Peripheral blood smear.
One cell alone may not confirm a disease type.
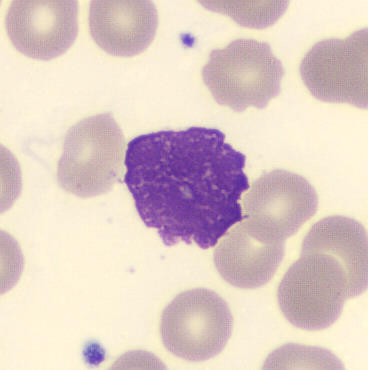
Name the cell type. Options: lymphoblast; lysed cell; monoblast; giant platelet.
This is a lysed cell.